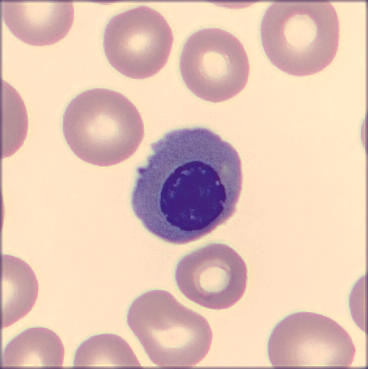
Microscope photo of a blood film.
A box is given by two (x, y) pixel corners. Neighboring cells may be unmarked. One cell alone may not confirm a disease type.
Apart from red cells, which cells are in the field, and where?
Erythroblast: (130, 124)-(243, 245)